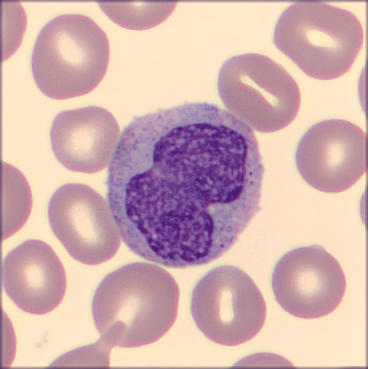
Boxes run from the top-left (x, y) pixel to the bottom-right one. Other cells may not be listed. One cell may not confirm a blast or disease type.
Peripheral blood smear.
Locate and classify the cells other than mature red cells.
Monocyte: (104, 101) to (265, 269)